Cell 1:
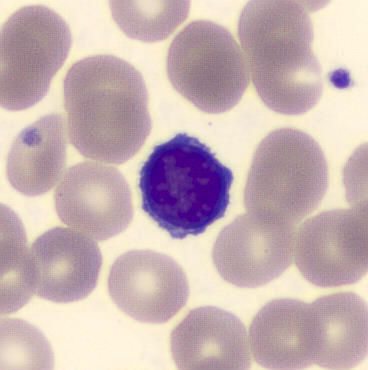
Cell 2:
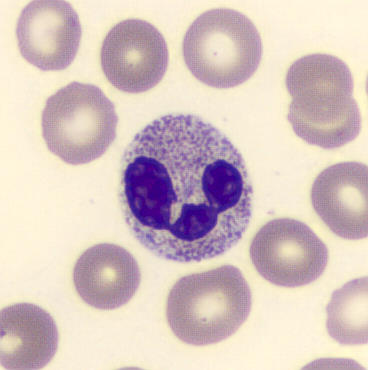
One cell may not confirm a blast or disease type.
Stained blood films; one typed cell per picture, not always from one patient.
Cell 1: lymphocyte
Cell 2: neutrophil